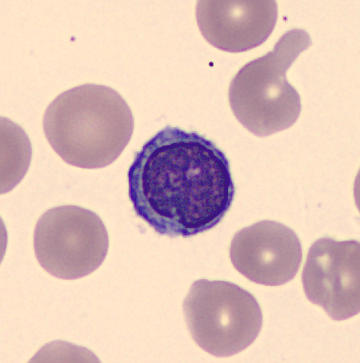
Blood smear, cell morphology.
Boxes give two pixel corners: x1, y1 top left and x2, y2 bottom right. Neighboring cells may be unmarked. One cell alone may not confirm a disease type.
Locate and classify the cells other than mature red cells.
Chronic lymphocytic leukemia cell: x1=127 y1=124 x2=236 y2=239